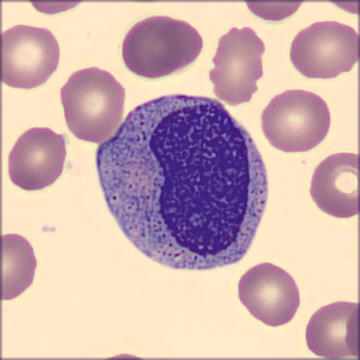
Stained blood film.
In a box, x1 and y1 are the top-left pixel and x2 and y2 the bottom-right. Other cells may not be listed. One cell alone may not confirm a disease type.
Acute promyelocytic leukemia (AML-M3) cell: x1=94 y1=92 x2=271 y2=272